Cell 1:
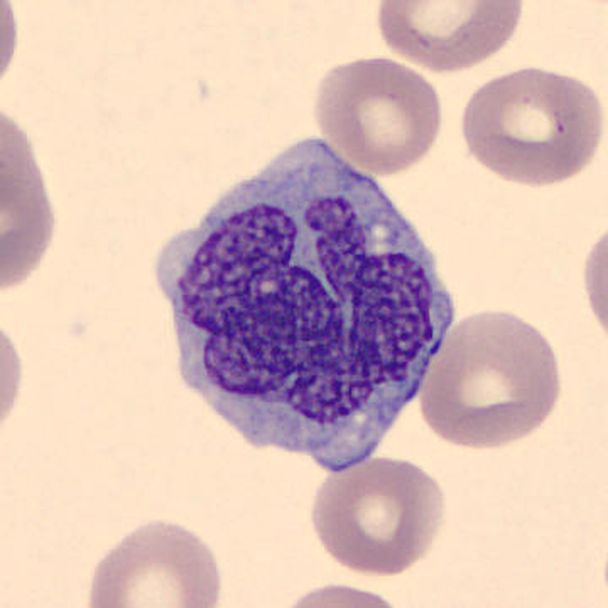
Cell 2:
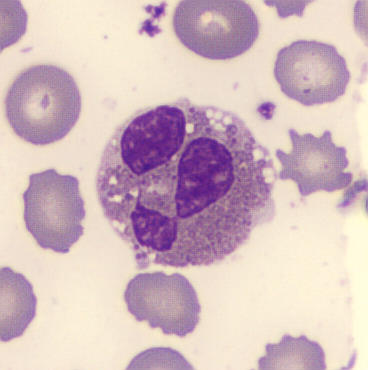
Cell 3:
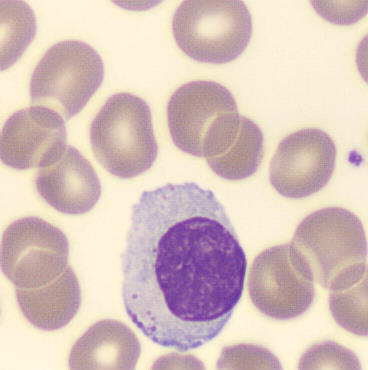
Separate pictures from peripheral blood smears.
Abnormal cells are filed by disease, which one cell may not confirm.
Cell 1: monocyte
Cell 2: eosinophil
Cell 3: large granular lymphocyte